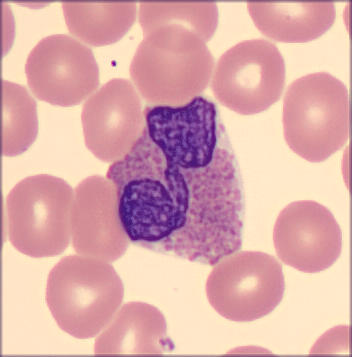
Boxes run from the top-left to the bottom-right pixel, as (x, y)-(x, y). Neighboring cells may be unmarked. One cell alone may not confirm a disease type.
Stained blood film.
Eosinophil: (107, 96)-(248, 267)